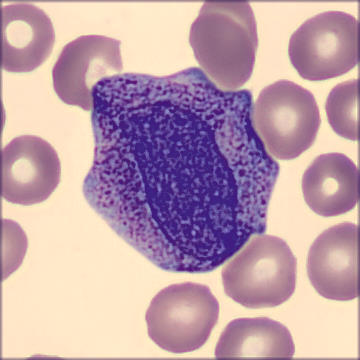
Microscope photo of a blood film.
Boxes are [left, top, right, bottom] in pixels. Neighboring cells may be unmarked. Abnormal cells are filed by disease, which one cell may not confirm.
[83, 64, 277, 275]: acute promyelocytic leukemia (AML-M3) cell